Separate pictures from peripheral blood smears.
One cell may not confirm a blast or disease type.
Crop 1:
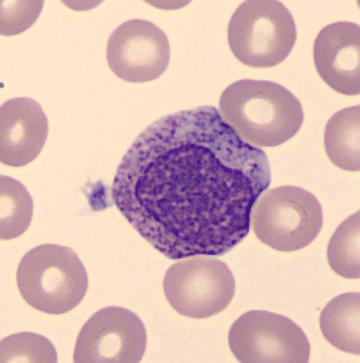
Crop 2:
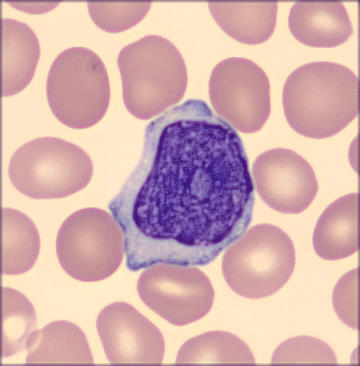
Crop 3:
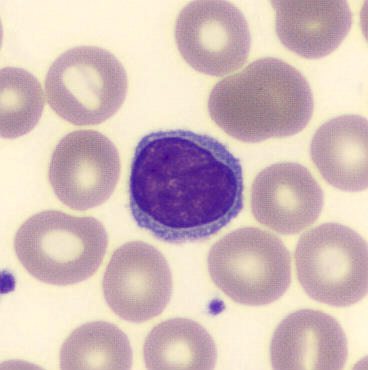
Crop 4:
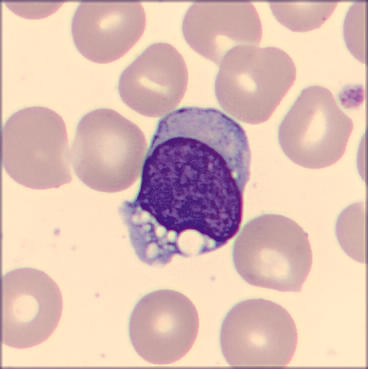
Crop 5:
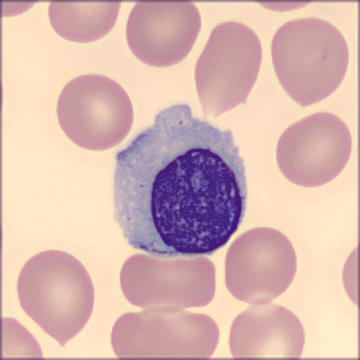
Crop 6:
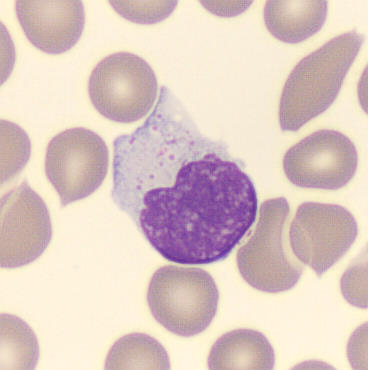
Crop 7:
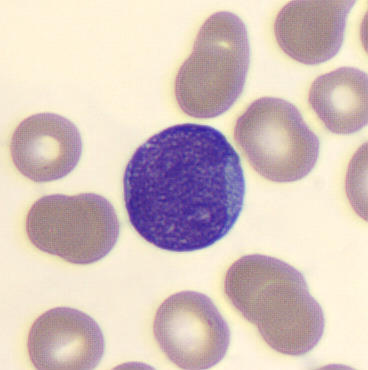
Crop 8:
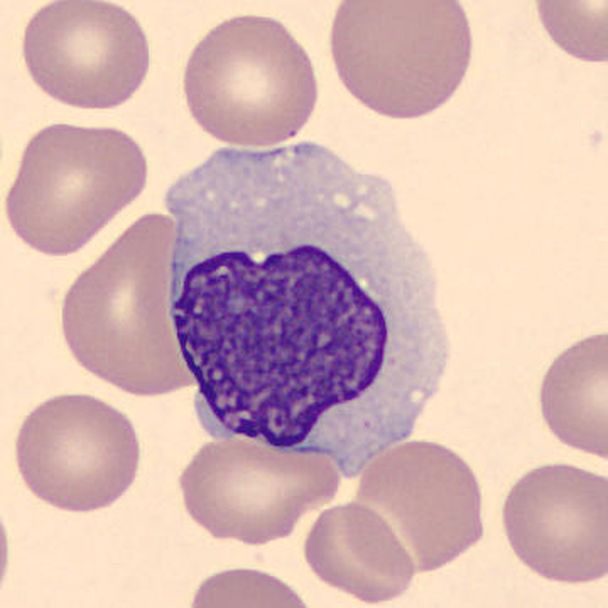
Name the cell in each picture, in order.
Crop 1: myelocyte
Crop 2: chronic lymphocytic leukemia cell
Crop 3: lymphocyte
Crop 4: chronic lymphocytic leukemia cell
Crop 5: large granular lymphocyte
Crop 6: large granular lymphocyte
Crop 7: myeloblast
Crop 8: hyperbasophilic/activated lymphocyte